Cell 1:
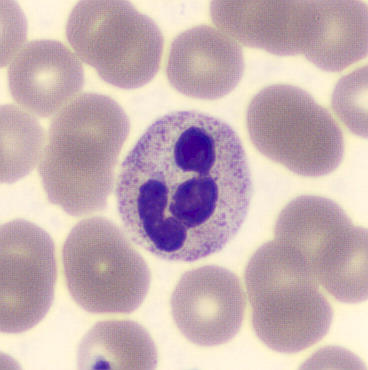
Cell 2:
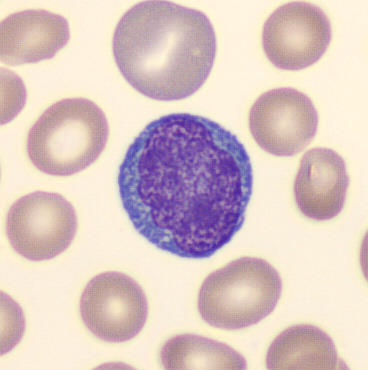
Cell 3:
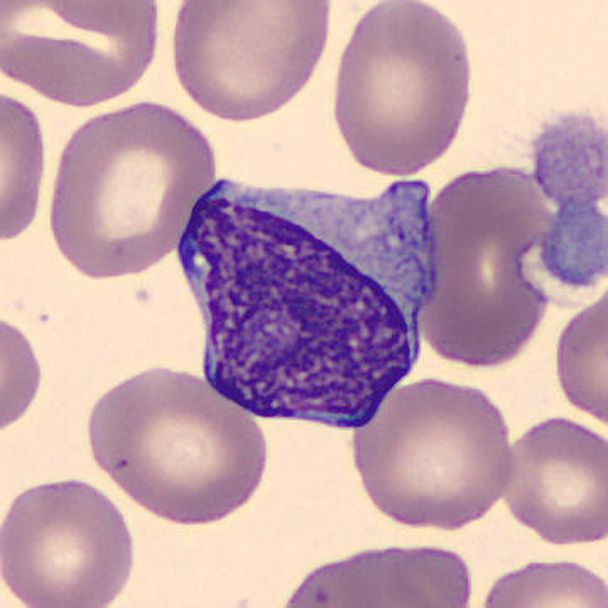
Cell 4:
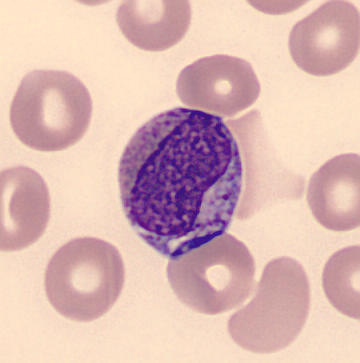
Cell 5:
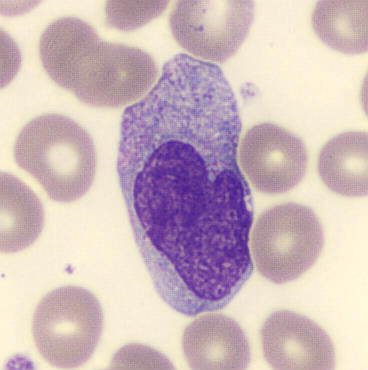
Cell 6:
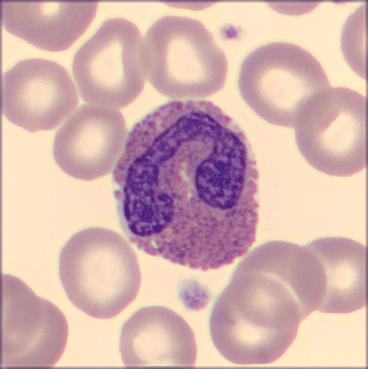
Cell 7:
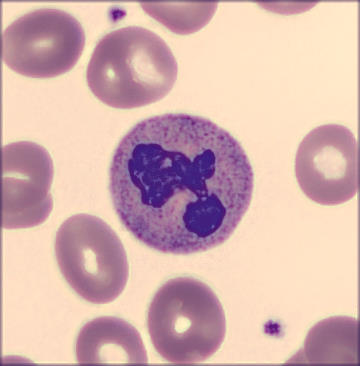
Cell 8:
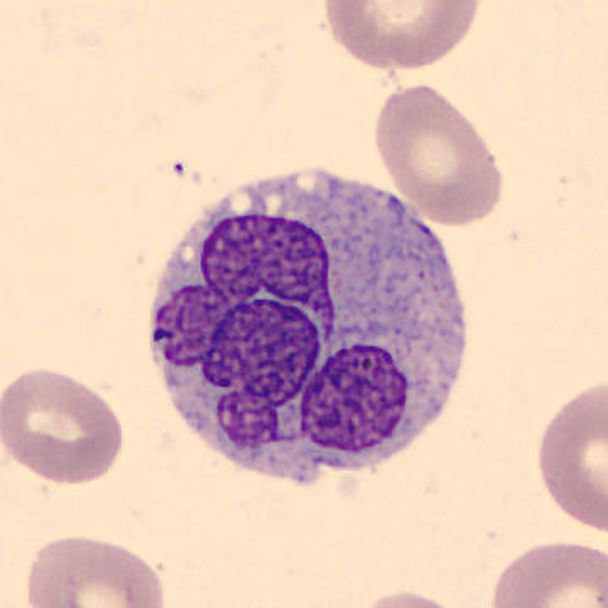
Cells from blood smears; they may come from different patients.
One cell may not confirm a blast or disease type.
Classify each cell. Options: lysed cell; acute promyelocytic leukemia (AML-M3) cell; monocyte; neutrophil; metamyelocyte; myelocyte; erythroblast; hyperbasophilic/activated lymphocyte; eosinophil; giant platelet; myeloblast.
Cell 1: neutrophil
Cell 2: hyperbasophilic/activated lymphocyte
Cell 3: myeloblast
Cell 4: myelocyte
Cell 5: monocyte
Cell 6: eosinophil
Cell 7: neutrophil
Cell 8: monocyte